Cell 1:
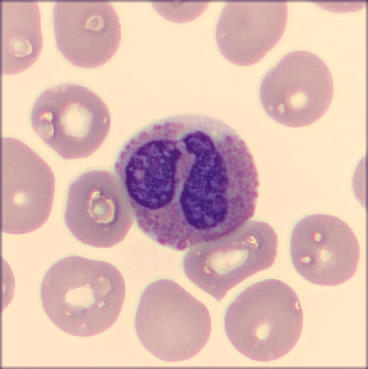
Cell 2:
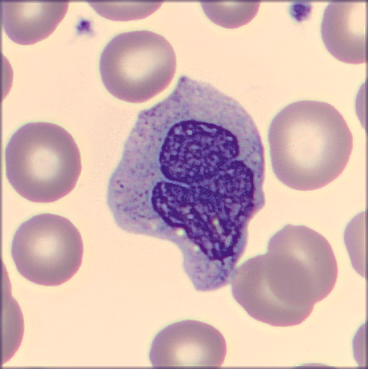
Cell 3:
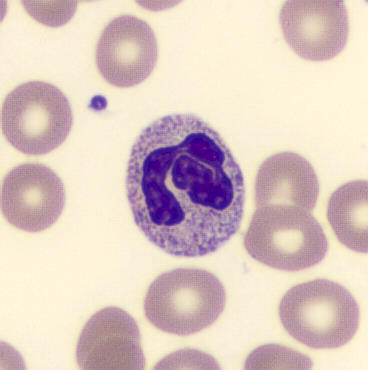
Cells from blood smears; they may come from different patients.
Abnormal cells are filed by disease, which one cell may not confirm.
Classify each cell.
Cell 1: eosinophil
Cell 2: monocyte
Cell 3: neutrophil